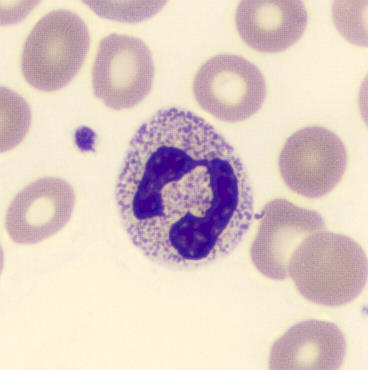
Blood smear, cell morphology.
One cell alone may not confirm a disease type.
Neutrophil.